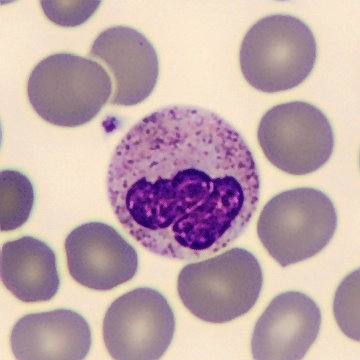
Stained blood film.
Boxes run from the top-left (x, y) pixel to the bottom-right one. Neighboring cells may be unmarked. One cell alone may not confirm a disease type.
(105, 104) to (262, 263): neutrophil